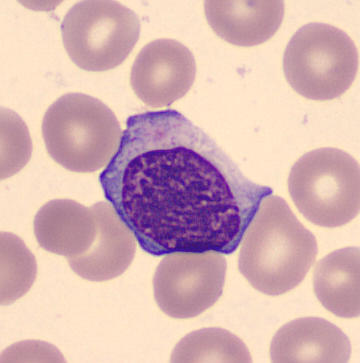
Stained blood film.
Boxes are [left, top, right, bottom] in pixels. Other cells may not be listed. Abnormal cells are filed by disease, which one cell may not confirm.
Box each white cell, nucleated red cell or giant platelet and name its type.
Hyperbasophilic/activated lymphocyte: [97, 109, 265, 256]